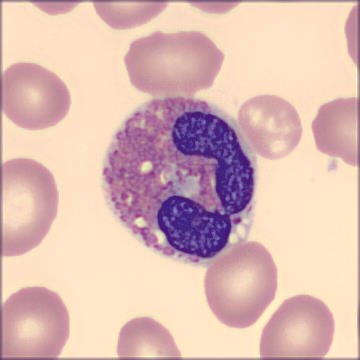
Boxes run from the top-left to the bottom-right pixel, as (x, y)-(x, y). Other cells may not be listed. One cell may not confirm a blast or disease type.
Blood smear, cell morphology.
(100, 94)-(259, 268): eosinophil